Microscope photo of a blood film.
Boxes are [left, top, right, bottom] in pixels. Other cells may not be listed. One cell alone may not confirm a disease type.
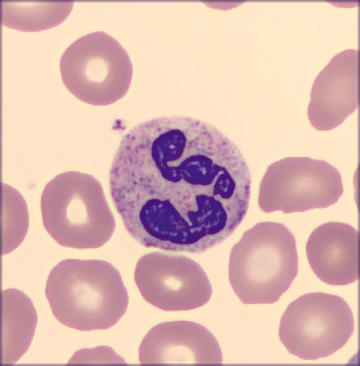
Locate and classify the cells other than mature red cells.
Neutrophil: [107, 114, 252, 256]